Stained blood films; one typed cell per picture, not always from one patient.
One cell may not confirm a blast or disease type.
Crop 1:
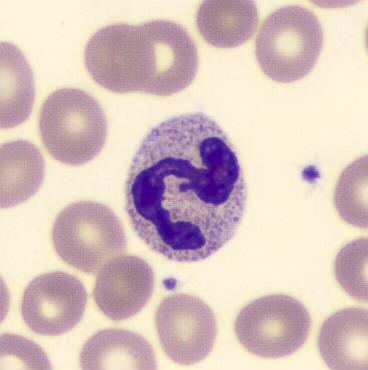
Neutrophil.
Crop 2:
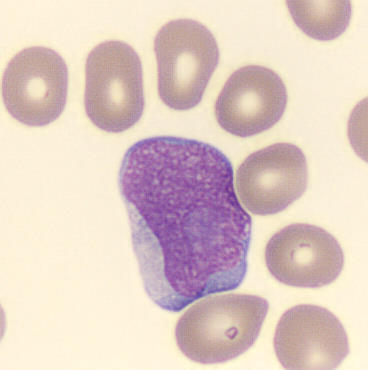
Undifferentiated blast.